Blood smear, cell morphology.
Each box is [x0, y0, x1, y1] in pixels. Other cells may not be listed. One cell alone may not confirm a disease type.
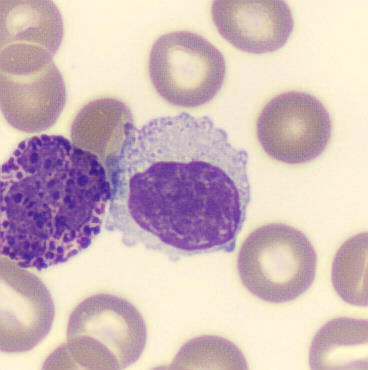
[101, 110, 255, 262]: large granular lymphocyte